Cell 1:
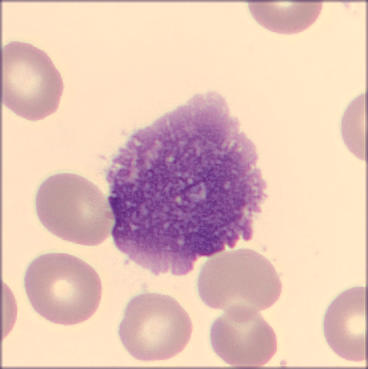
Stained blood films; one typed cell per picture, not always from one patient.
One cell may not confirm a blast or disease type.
Lysed cell.
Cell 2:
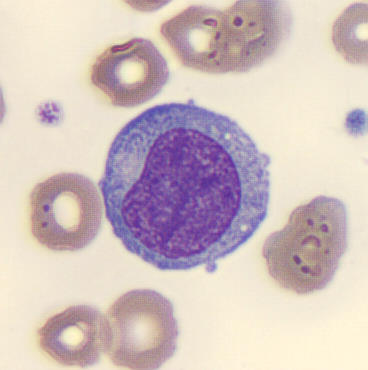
Monoblast.
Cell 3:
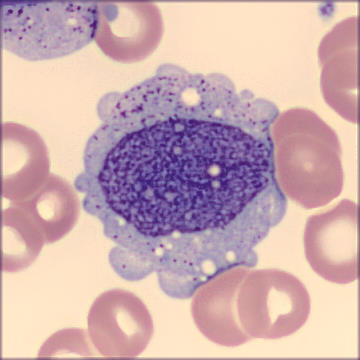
Monoblast.
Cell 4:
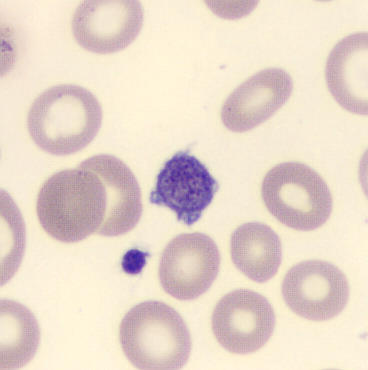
Giant platelet.
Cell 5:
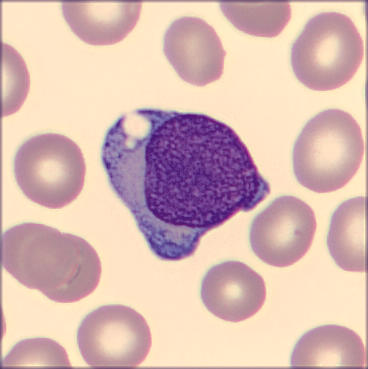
Myeloblast.
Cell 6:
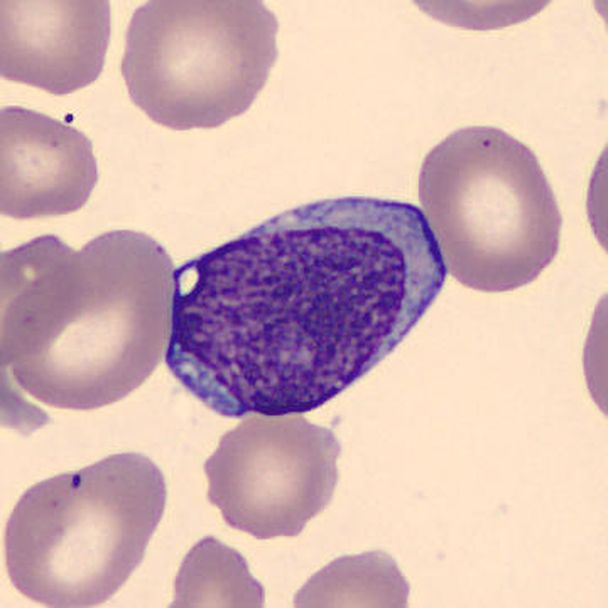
Myeloblast.